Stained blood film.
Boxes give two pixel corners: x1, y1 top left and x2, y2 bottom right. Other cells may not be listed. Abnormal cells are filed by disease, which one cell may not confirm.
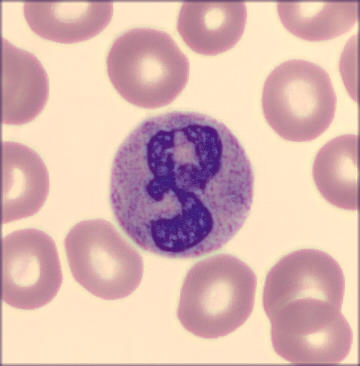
x1=108 y1=109 x2=255 y2=260: neutrophil